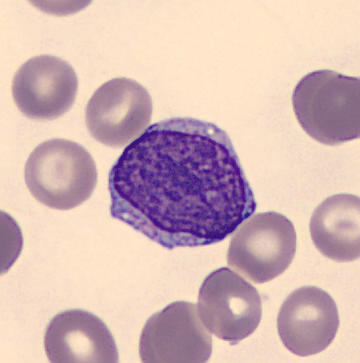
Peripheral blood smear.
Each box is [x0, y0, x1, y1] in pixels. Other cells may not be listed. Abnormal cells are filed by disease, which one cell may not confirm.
Lymphoblast: [105, 115, 256, 252]